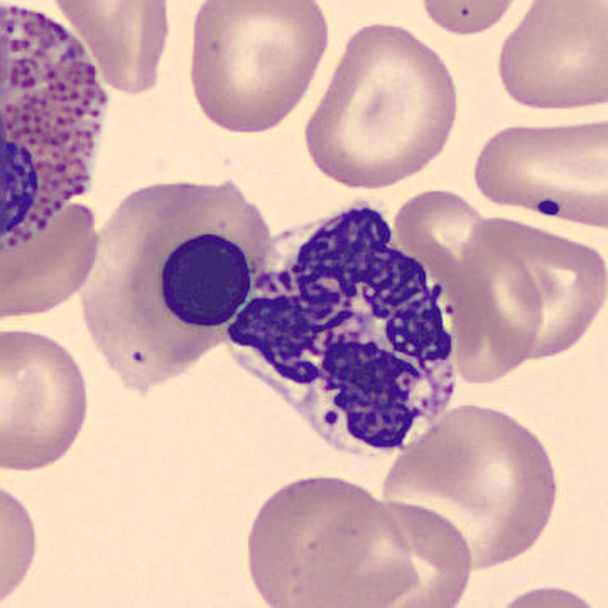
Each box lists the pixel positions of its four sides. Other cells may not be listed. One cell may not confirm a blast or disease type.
Microscope photo of a blood film.
left=79, top=180, right=273, bottom=392: erythroblast
left=228, top=200, right=457, bottom=456: basophil